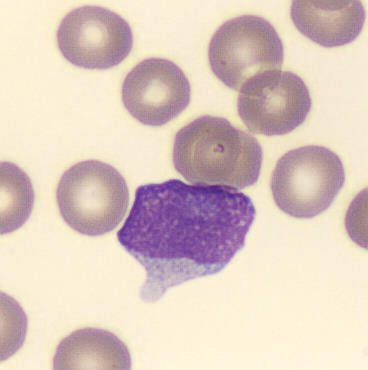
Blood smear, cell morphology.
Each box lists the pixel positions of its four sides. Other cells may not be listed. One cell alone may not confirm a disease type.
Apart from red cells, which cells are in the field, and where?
Undifferentiated blast: left=116, top=171, right=258, bottom=303